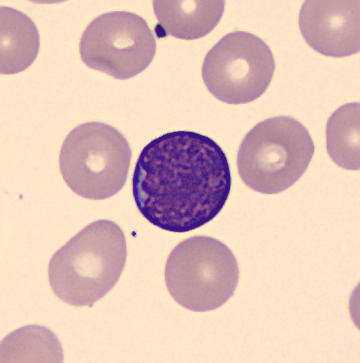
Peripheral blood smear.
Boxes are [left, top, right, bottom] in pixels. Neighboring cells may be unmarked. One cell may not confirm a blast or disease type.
[130, 127, 231, 234]: lymphoblast